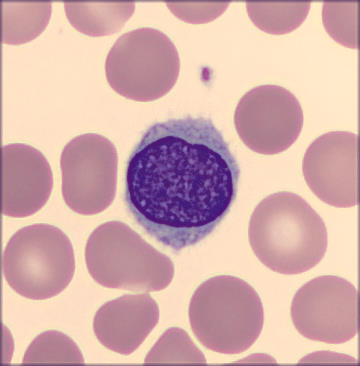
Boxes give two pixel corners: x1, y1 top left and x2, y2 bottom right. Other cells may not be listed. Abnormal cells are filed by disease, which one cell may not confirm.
Peripheral blood smear.
Lymphocyte: x1=123 y1=114 x2=239 y2=249